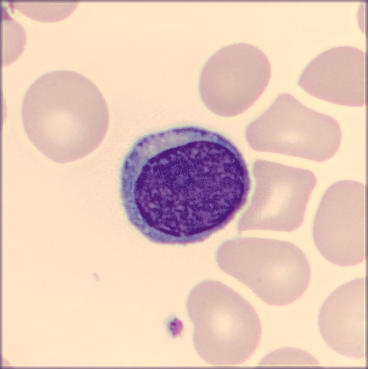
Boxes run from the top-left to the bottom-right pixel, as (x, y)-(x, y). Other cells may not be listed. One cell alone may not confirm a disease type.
Stained blood film.
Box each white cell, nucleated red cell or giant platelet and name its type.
Lymphocyte: (118, 123)-(252, 247)